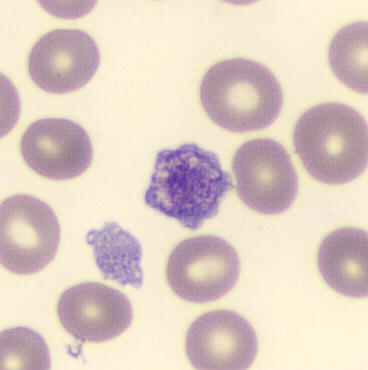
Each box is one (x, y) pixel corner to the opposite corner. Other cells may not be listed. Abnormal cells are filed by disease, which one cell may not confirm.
Peripheral blood smear.
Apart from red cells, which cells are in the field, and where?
Giant platelet: (141, 140) to (231, 229)